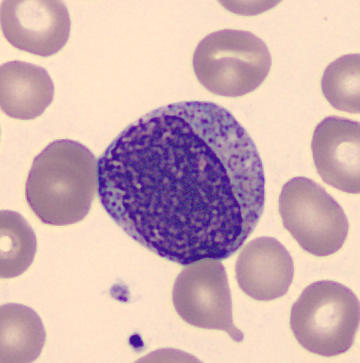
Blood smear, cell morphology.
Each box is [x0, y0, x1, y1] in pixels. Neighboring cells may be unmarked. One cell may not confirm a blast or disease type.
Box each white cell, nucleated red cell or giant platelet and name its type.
Promyelocyte: [93, 98, 267, 266]